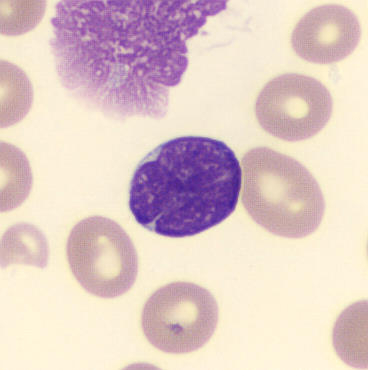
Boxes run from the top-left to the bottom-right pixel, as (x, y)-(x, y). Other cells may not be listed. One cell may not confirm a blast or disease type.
Blood smear, cell morphology.
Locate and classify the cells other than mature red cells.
Lysed cell: (54, 0)-(199, 70)
Mantle cell lymphoma cell: (126, 133)-(243, 241)